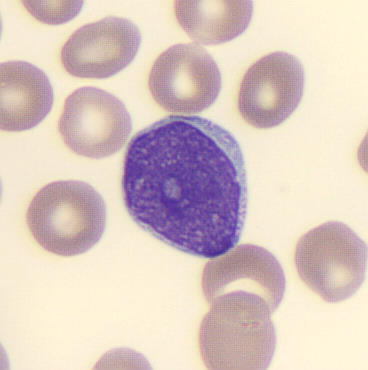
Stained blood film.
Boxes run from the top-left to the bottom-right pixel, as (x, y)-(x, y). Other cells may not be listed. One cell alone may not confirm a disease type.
Undifferentiated blast: (119, 112)-(253, 260)